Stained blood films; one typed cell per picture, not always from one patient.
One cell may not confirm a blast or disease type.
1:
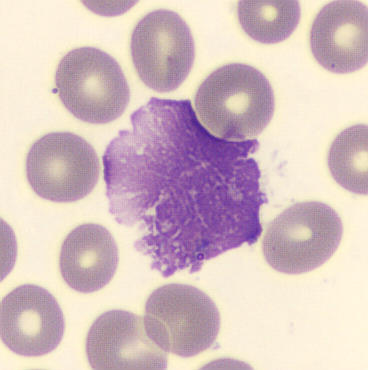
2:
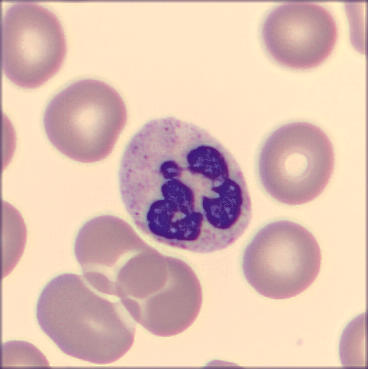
1: lysed cell
2: neutrophil